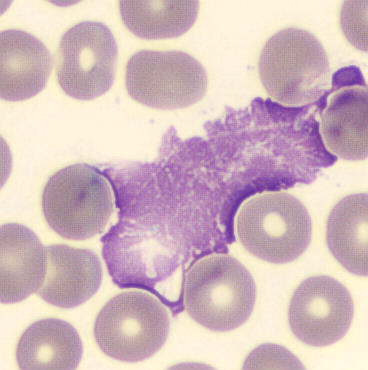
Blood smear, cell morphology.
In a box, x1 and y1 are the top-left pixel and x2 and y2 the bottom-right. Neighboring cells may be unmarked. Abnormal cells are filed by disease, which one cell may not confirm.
Lysed cell: x1=82 y1=77 x2=331 y2=300